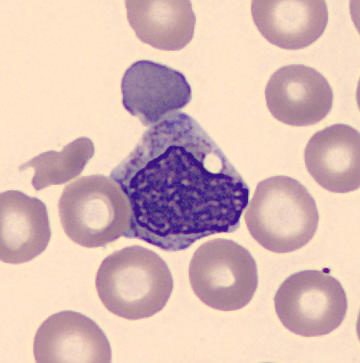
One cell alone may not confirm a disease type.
Blood smear, cell morphology.
Classified as a myelocyte.